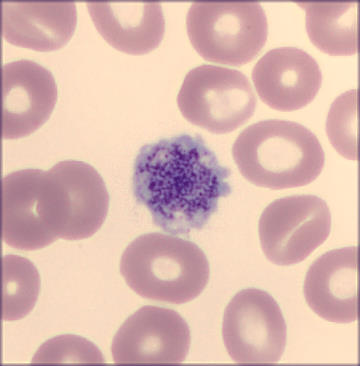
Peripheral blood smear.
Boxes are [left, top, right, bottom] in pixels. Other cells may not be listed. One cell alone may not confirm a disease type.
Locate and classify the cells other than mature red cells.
Giant platelet: [130, 132, 228, 238]